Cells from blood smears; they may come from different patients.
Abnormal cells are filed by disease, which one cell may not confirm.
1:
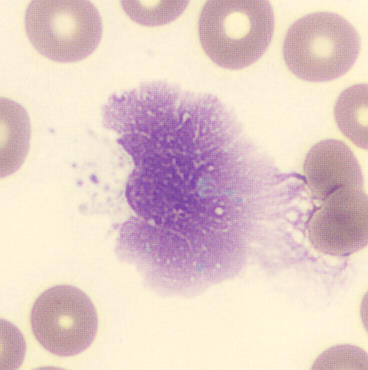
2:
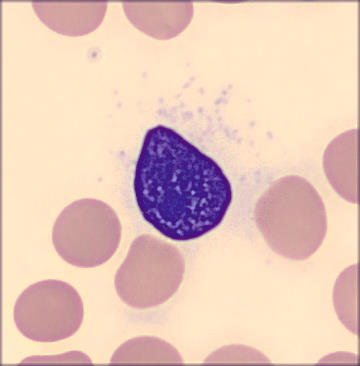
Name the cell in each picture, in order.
1: lysed cell
2: lysed cell